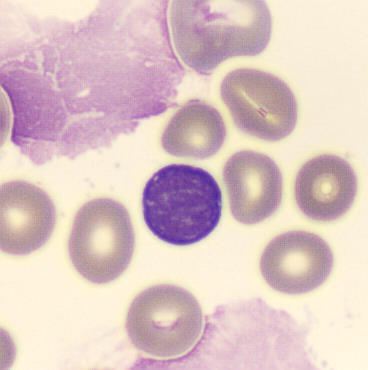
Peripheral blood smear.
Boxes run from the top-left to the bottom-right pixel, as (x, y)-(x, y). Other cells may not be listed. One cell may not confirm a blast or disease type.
Lysed cell: (4, 1)-(181, 156)
Follicular lymphoma cell: (138, 160)-(224, 249)